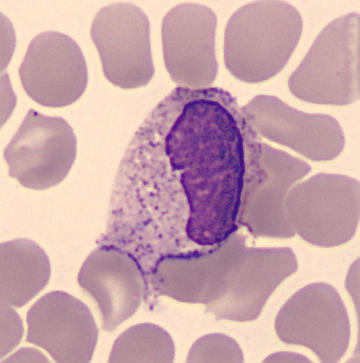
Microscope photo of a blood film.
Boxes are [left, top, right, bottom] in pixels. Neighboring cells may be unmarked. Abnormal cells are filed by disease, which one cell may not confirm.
[98, 83, 251, 300]: metamyelocyte